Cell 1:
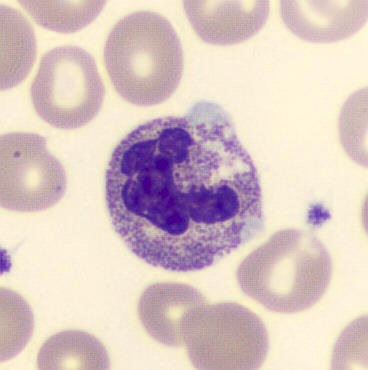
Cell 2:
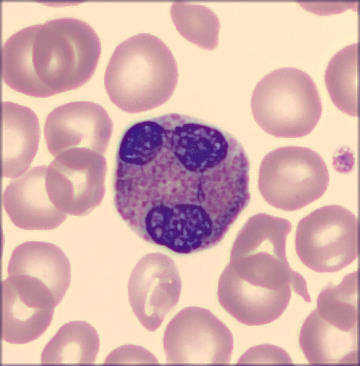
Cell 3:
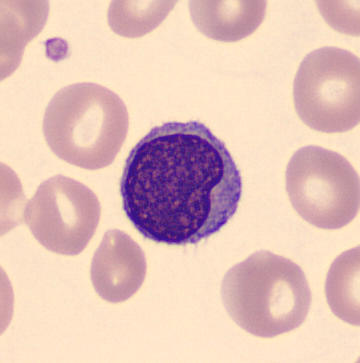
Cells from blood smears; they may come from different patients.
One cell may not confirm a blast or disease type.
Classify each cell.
Cell 1: neutrophil
Cell 2: eosinophil
Cell 3: marginal zone lymphoma cell